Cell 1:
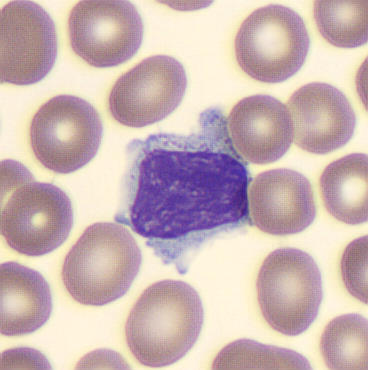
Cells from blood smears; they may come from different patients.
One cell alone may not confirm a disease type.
Large granular lymphocyte.
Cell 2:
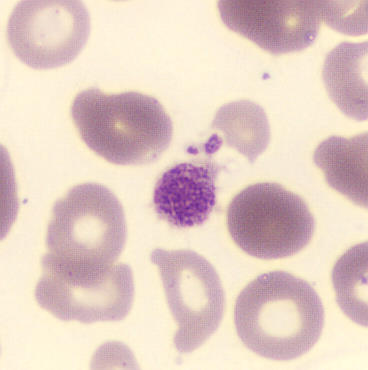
Giant platelet.
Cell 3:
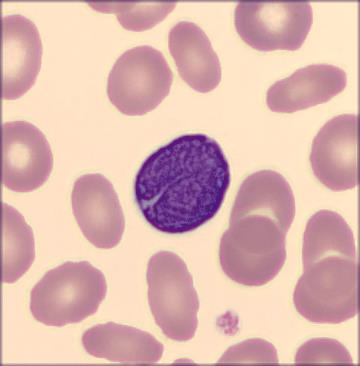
Lymphoblast.
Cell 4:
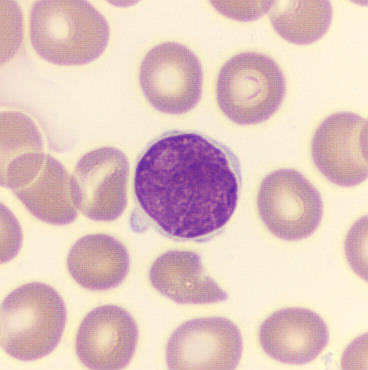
Sézary cell.